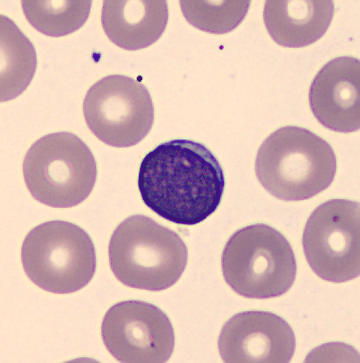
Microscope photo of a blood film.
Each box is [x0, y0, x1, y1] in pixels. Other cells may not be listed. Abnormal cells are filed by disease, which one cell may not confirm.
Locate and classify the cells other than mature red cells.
Chronic lymphocytic leukemia cell: [137, 135, 226, 224]